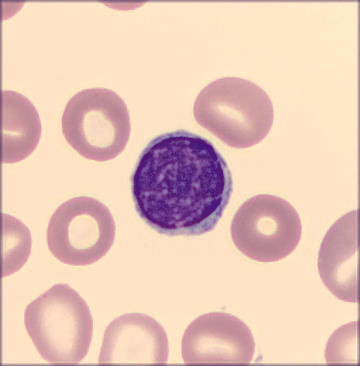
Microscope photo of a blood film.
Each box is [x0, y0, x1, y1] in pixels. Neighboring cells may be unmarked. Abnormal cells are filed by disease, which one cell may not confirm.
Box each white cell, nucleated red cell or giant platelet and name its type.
Chronic lymphocytic leukemia cell: [129, 128, 233, 238]